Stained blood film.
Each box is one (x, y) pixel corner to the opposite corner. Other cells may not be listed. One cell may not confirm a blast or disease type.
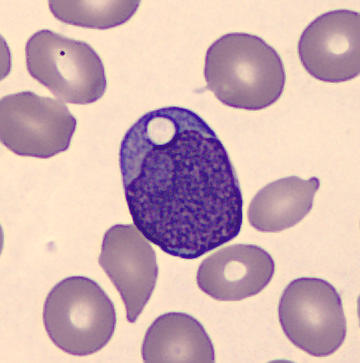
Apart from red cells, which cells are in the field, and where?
Myeloblast: (116, 106) to (245, 260)